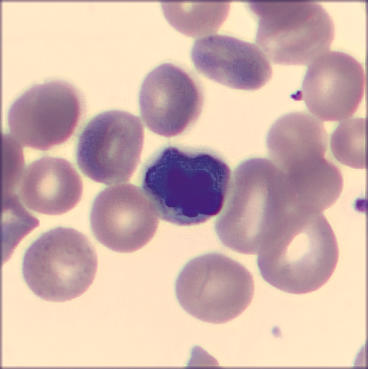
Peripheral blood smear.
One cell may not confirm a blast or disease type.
Cell type: erythroblast.